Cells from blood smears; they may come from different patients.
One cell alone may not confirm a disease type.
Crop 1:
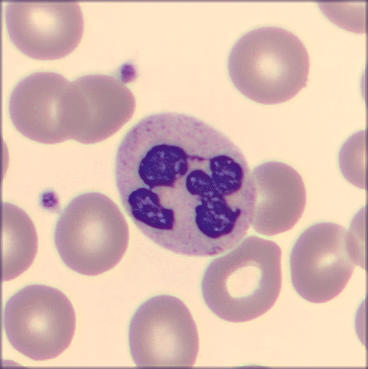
Neutrophil.
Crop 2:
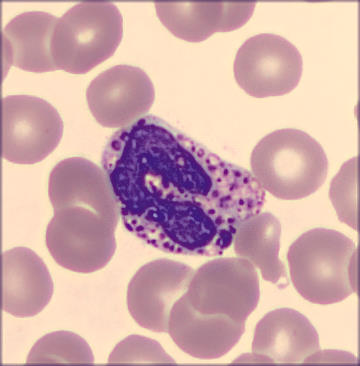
Basophil.
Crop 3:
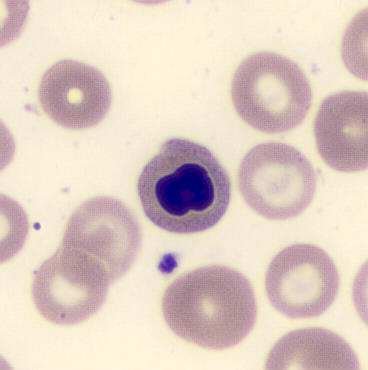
Erythroblast.